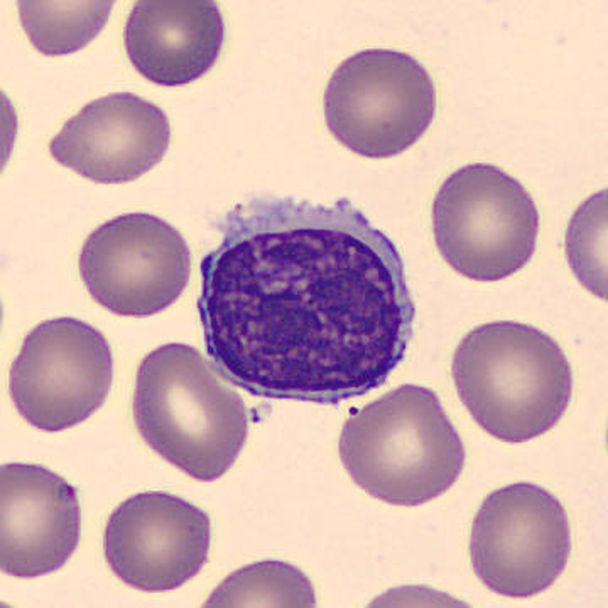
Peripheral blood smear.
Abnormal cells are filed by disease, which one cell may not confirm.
Classified as a marginal zone lymphoma cell.